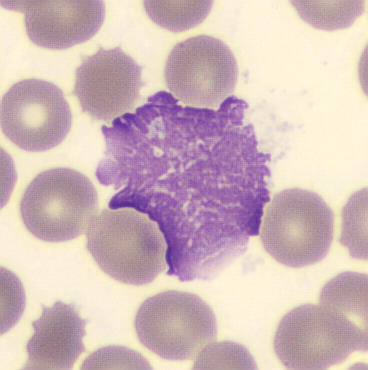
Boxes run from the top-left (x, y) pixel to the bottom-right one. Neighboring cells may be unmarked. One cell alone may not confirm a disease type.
Stained blood film.
Lysed cell: (97, 88) to (273, 283)